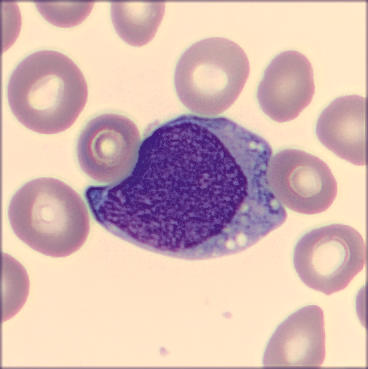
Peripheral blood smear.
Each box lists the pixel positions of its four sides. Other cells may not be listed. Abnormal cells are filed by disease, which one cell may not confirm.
Myeloblast: left=83, top=111, right=286, bottom=263